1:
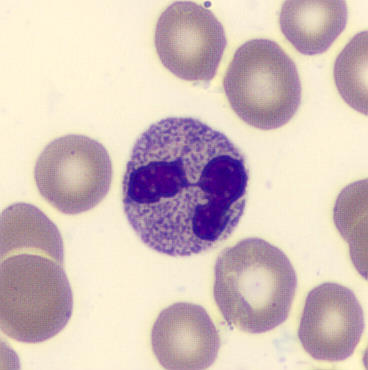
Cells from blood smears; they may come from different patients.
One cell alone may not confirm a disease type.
Neutrophil.
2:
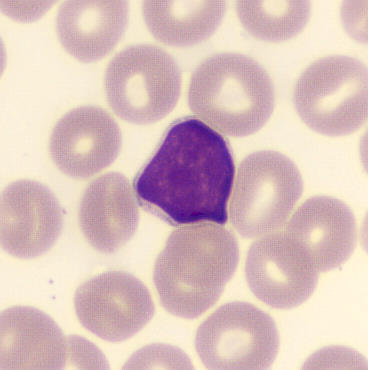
Follicular lymphoma cell.
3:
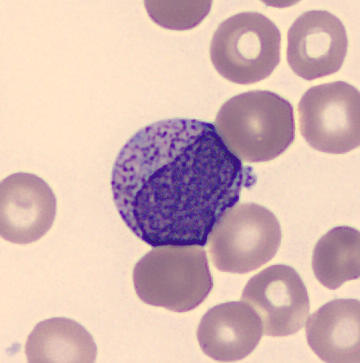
Large granular lymphocyte.
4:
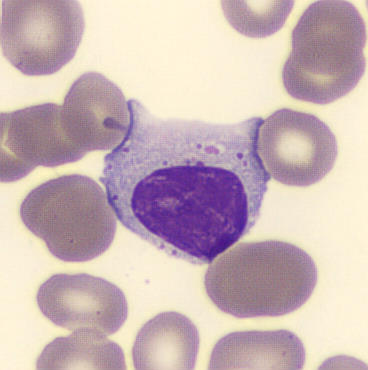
Large granular lymphocyte.